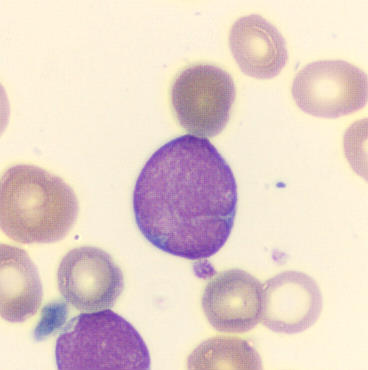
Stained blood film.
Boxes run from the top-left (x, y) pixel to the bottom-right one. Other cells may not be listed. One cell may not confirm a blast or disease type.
Lymphoblast: (129, 131) to (240, 260)